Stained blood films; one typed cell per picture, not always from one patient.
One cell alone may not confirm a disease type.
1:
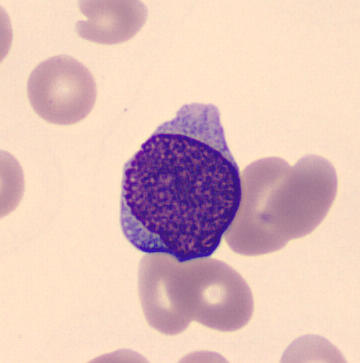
Lymphoblast.
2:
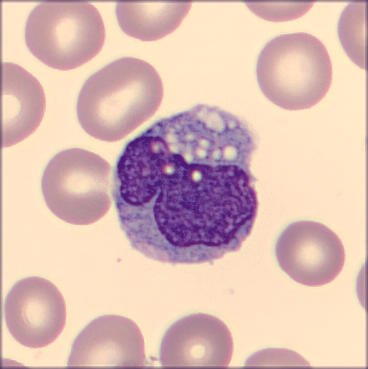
Monocyte.